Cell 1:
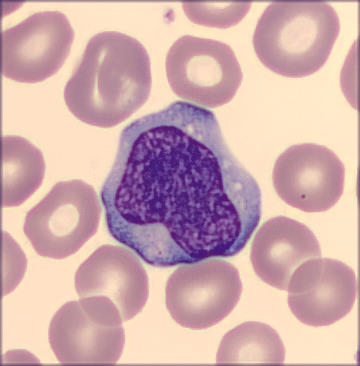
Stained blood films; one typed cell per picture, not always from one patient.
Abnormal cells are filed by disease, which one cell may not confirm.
Hyperbasophilic/activated lymphocyte.
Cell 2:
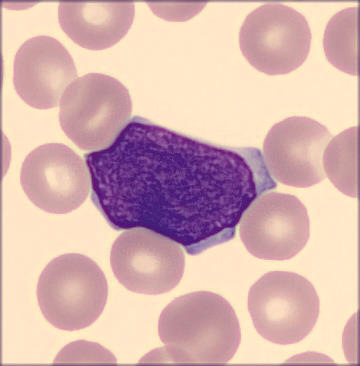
Sézary cell.